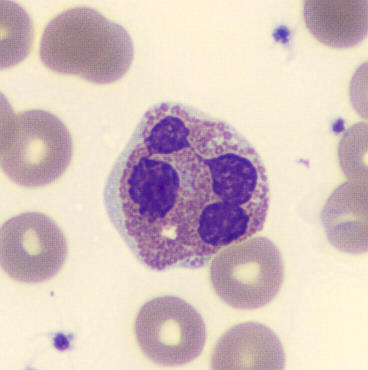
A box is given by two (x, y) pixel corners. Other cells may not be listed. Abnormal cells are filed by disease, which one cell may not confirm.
Peripheral blood smear.
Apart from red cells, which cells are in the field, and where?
Eosinophil: (101, 100)-(273, 273)